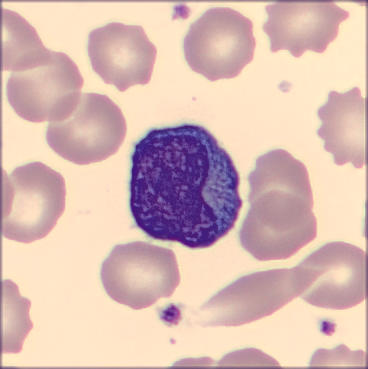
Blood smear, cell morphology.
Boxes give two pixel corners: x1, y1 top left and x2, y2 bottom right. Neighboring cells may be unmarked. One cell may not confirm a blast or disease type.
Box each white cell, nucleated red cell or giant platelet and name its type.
Hyperbasophilic/activated lymphocyte: x1=126 y1=121 x2=242 y2=248